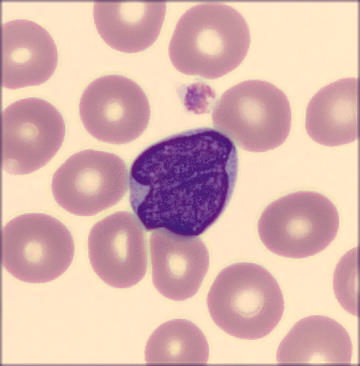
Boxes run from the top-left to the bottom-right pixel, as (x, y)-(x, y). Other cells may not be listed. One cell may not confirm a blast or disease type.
Peripheral blood smear.
Follicular lymphoma cell: (127, 124)-(240, 239)